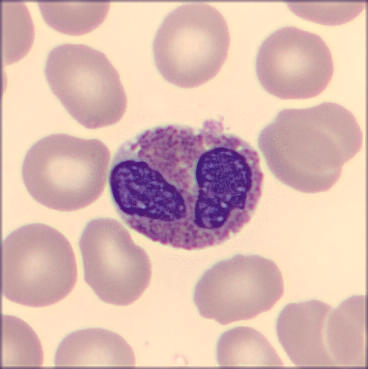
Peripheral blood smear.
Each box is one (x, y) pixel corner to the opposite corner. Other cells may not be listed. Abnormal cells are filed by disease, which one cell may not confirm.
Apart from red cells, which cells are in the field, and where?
Eosinophil: (107, 119) to (264, 252)